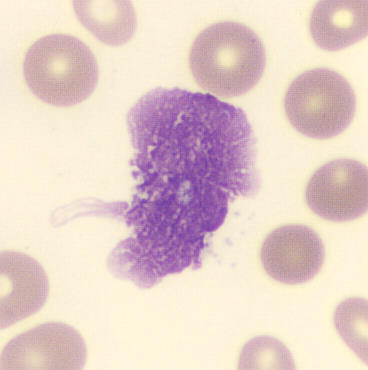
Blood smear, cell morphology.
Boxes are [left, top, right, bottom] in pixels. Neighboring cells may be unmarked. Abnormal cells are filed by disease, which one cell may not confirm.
Lysed cell: [113, 85, 260, 288]